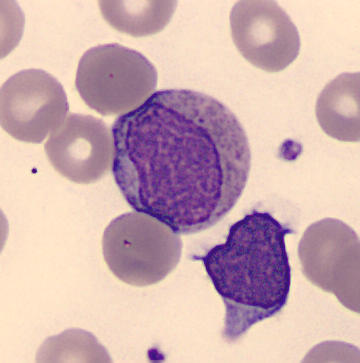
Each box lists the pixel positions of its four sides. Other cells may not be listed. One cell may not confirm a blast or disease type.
Blood smear, cell morphology.
Myelocyte: left=107, top=86, right=251, bottom=234
Lymphocyte: left=184, top=214, right=291, bottom=337